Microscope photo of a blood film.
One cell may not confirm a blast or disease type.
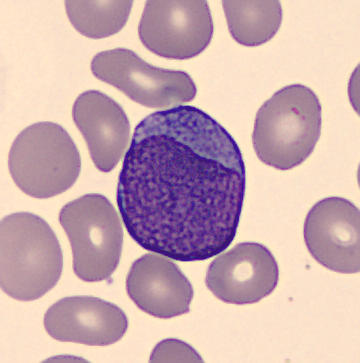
The cell is a myeloblast.